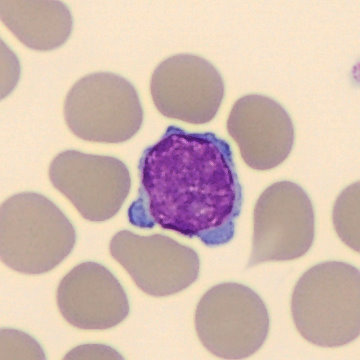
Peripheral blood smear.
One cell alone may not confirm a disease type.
Lymphocyte.